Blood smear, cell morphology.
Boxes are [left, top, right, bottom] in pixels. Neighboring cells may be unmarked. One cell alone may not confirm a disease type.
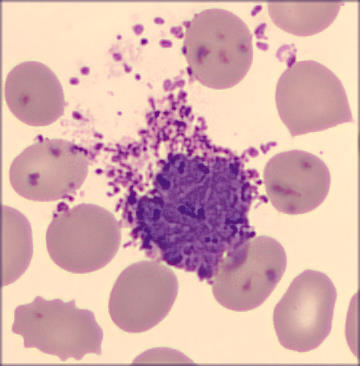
Lysed cell: [114, 96, 256, 273]